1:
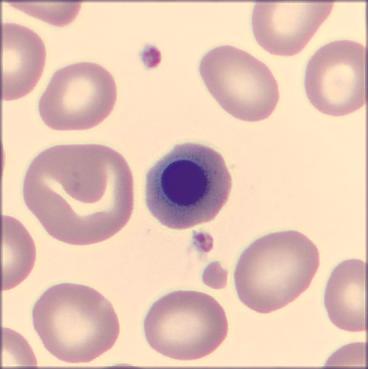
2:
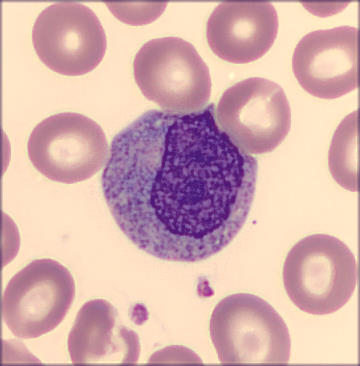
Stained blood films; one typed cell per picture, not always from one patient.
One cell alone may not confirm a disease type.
1: erythroblast
2: myelocyte